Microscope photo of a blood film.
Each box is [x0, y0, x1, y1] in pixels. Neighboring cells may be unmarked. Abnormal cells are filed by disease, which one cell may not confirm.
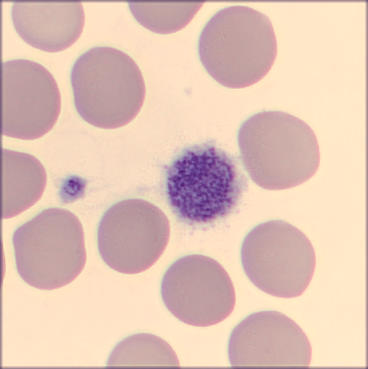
Giant platelet: [162, 141, 240, 224]